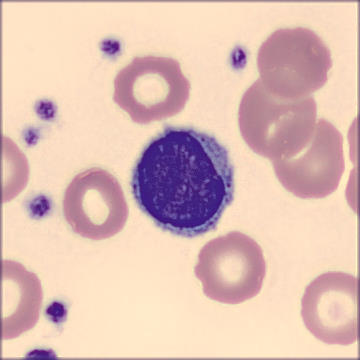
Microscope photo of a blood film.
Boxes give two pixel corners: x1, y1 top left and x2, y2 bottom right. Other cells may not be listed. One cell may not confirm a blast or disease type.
x1=130 y1=123 x2=236 y2=240: large granular lymphocyte